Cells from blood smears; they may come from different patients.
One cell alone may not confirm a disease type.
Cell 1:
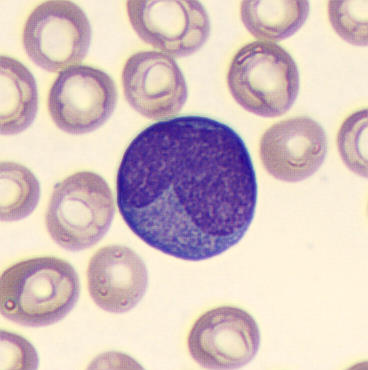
Acute promyelocytic leukemia (AML-M3) cell.
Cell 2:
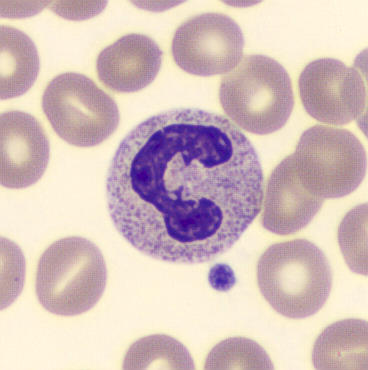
Neutrophil.